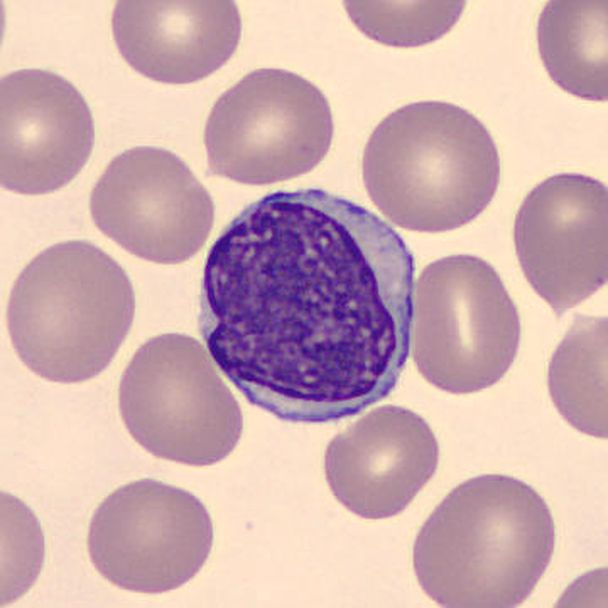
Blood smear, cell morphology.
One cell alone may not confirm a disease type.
Classified as a marginal zone lymphoma cell.